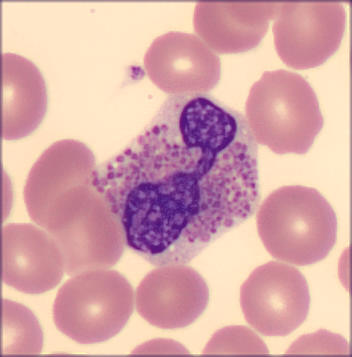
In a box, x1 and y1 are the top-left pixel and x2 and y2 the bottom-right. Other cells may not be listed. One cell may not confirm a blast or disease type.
Stained blood film.
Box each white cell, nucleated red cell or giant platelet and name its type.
Eosinophil: x1=102 y1=94 x2=262 y2=268